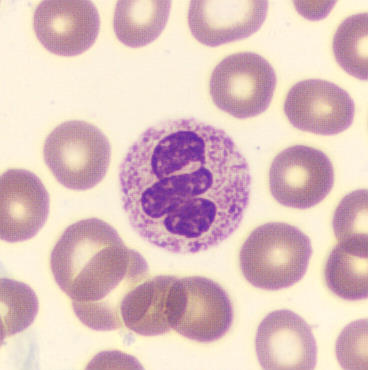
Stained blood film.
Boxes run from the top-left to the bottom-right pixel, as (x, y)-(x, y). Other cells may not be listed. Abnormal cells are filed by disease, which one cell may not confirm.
Neutrophil: (115, 114)-(255, 258)